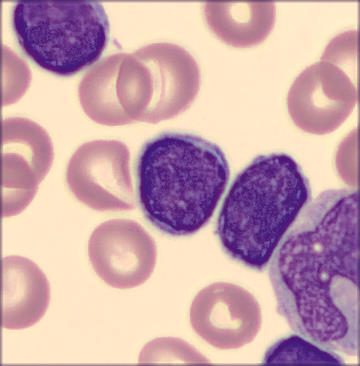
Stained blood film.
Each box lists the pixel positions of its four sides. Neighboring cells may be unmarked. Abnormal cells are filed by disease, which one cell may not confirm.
Chronic lymphocytic leukemia cell: left=134, top=130, right=229, bottom=237
Chronic lymphocytic leukemia cell: left=215, top=150, right=311, bottom=271
Chronic lymphocytic leukemia cell: left=252, top=334, right=355, bottom=366
3 cells are marked: chronic lymphocytic leukemia cell (3).